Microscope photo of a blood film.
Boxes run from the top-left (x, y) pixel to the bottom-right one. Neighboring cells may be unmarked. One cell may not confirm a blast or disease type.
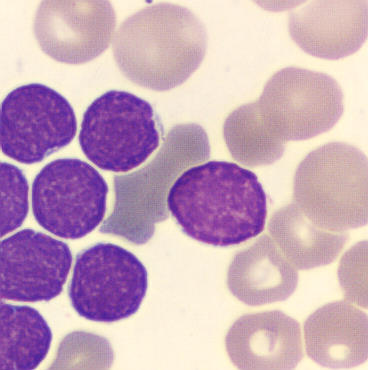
Follicular lymphoma cell: (0, 230) to (71, 302)
Follicular lymphoma cell: (68, 241) to (148, 323)
Follicular lymphoma cell: (76, 89) to (163, 171)
Follicular lymphoma cell: (168, 159) to (269, 248)
4 cells are marked: follicular lymphoma cell (4).